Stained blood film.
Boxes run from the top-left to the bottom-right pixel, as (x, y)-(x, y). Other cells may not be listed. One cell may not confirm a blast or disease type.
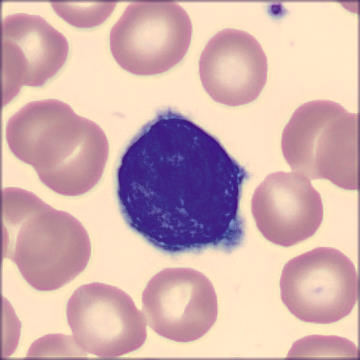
Sézary cell: (113, 109)-(249, 256)